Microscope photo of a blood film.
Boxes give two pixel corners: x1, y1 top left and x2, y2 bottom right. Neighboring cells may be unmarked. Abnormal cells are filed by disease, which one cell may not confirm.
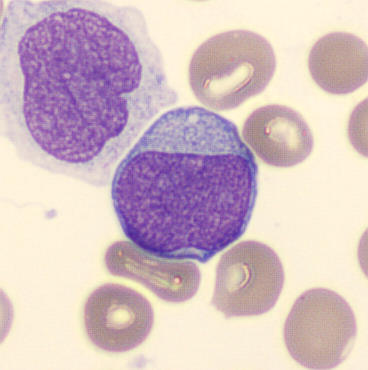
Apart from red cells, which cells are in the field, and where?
Monoblast: x1=0 y1=5 x2=128 y2=150
Monoblast: x1=109 y1=103 x2=261 y2=264